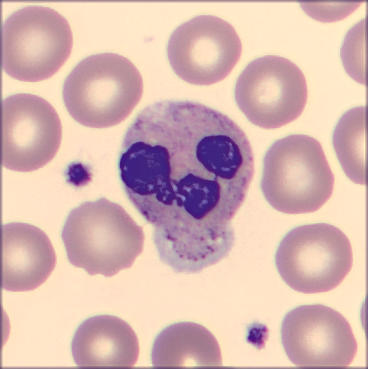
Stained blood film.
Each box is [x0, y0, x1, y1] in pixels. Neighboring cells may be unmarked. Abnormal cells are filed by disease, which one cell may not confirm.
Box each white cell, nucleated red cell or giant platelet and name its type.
Neutrophil: [116, 98, 258, 275]